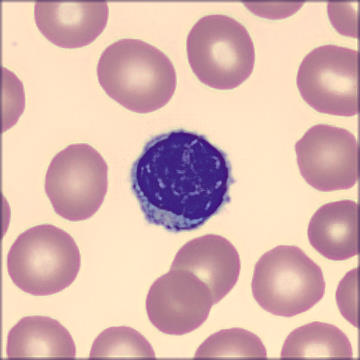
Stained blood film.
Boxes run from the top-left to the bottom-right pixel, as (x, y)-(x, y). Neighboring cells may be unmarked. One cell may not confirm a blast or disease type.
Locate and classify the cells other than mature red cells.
Chronic lymphocytic leukemia cell: (129, 126)-(235, 234)